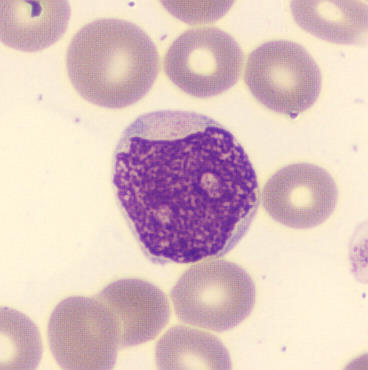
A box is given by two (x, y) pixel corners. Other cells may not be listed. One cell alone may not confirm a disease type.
Stained blood film.
(110, 109)-(262, 267): myeloblast